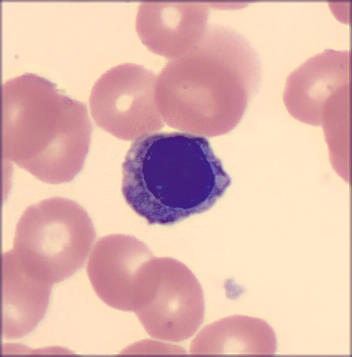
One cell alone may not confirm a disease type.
Blood smear, cell morphology.
Erythroblast.